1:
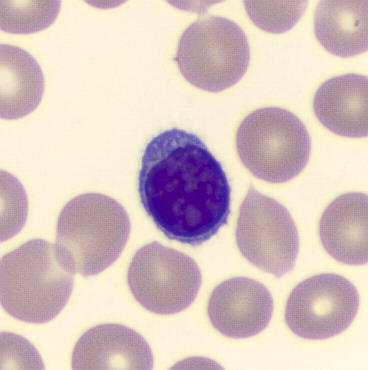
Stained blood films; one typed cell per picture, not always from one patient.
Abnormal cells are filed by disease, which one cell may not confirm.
Lymphocyte.
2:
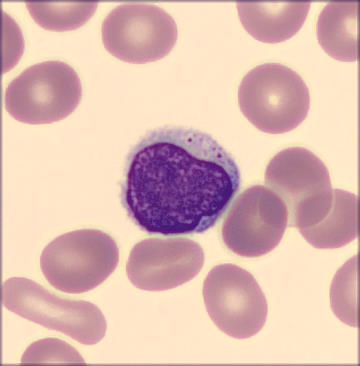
Large granular lymphocyte.
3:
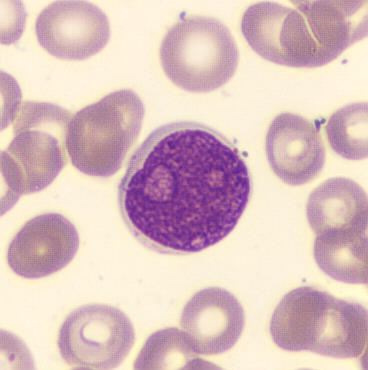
Lymphoblast.